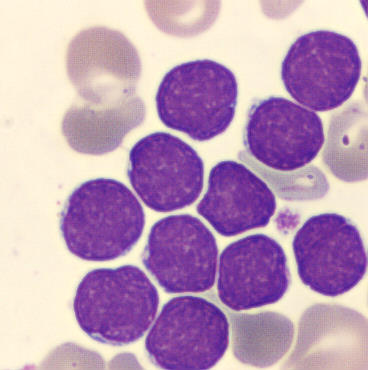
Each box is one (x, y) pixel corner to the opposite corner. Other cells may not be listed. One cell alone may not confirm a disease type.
Peripheral blood smear.
Follicular lymphoma cell: (57, 174) to (145, 261)
Follicular lymphoma cell: (70, 263) to (161, 346)
Follicular lymphoma cell: (153, 56) to (239, 140)
Follicular lymphoma cell: (198, 158) to (275, 237)
Follicular lymphoma cell: (208, 228) to (290, 308)
Follicular lymphoma cell: (271, 25) to (351, 100)
6 cells are marked: follicular lymphoma cell (6).